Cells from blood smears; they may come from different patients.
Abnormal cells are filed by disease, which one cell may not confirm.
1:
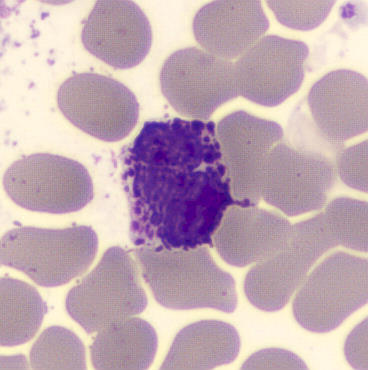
Basophil.
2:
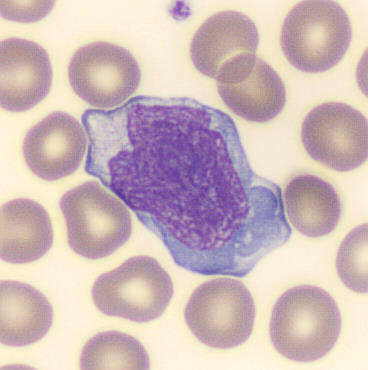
Hyperbasophilic/activated lymphocyte.
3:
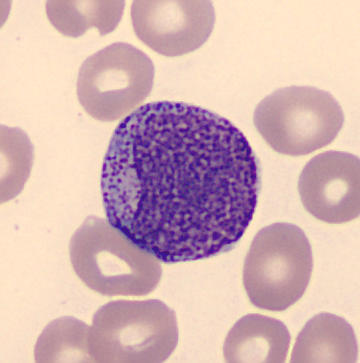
Promyelocyte.
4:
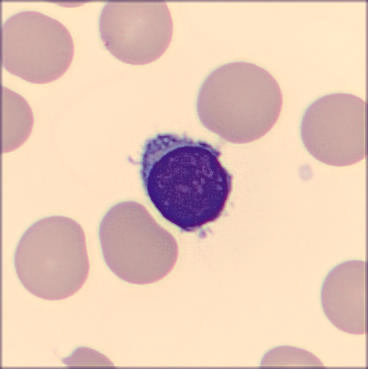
Chronic lymphocytic leukemia cell.
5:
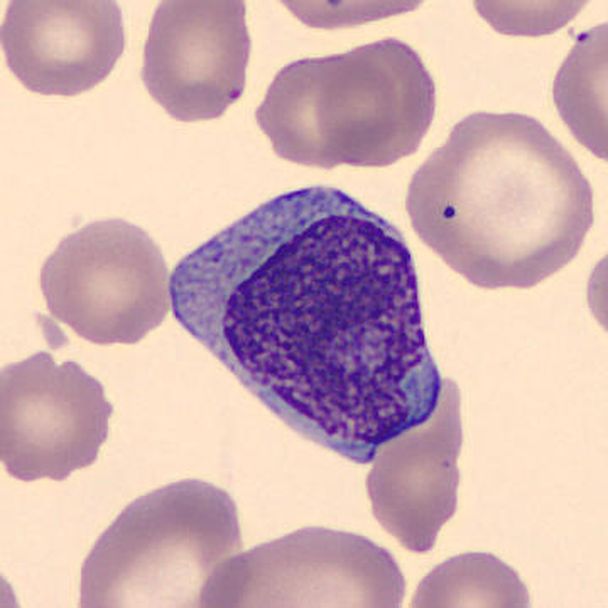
Myeloblast.
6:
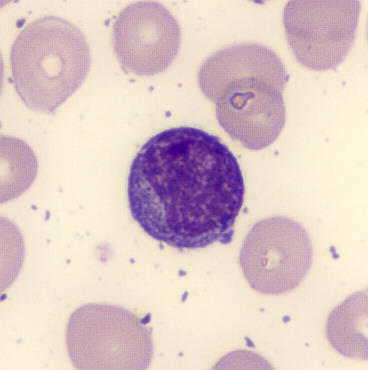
Lymphoblast.
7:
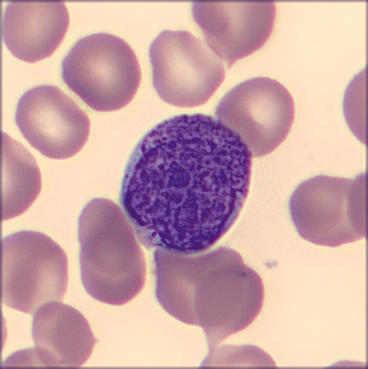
Myelocyte.
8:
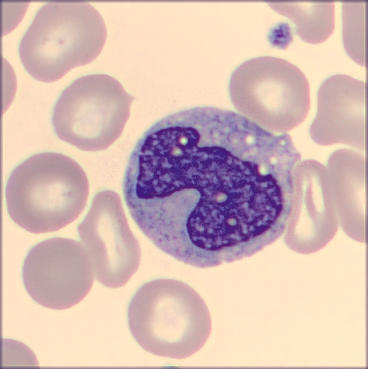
Monocyte.